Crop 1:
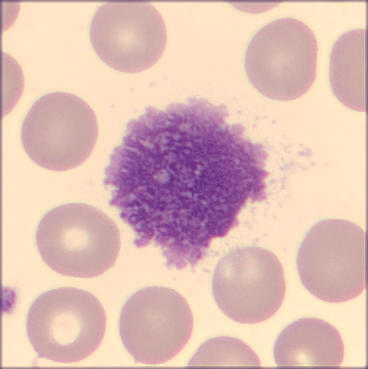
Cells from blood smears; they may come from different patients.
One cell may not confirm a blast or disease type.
Lysed cell.
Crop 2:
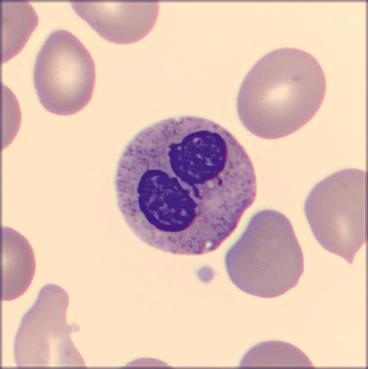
Neutrophil.
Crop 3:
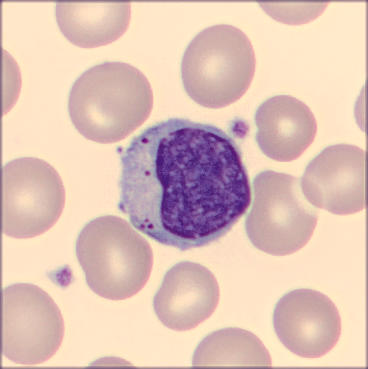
Large granular lymphocyte.
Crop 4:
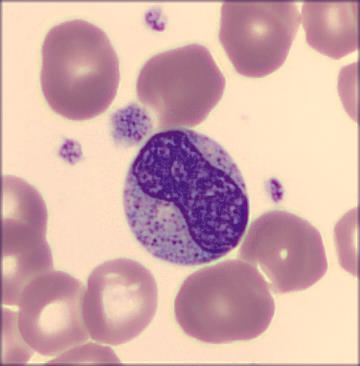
Metamyelocyte.